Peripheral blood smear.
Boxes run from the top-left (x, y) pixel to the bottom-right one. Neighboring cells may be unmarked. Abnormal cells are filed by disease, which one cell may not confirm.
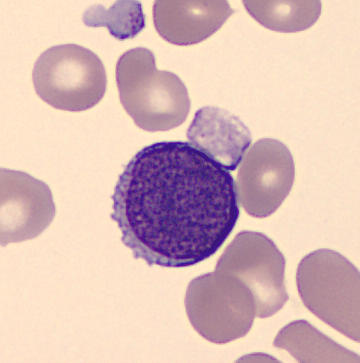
Myeloblast: (108, 139) to (239, 270)